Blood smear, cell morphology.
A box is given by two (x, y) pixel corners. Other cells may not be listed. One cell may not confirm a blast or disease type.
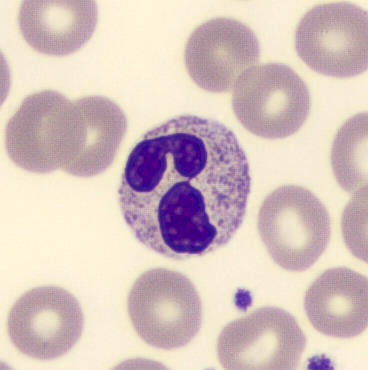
Neutrophil: (116, 112)-(254, 261)